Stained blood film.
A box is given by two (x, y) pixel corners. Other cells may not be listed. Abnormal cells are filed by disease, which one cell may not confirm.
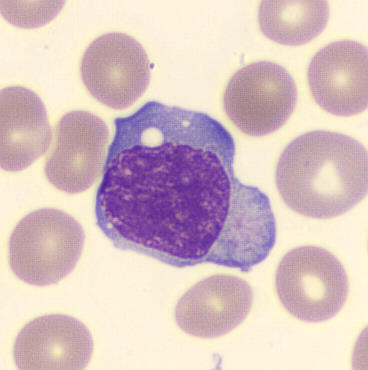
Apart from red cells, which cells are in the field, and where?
Hyperbasophilic/activated lymphocyte: (92, 98)-(272, 273)